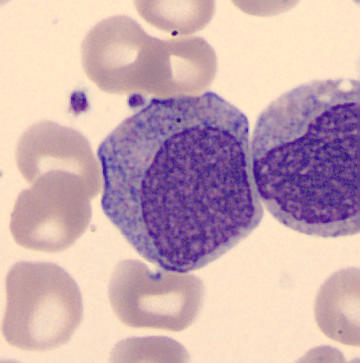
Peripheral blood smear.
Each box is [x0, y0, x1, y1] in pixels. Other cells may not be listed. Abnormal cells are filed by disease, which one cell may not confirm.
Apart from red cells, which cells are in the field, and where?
Monocyte: [95, 91, 260, 275]
Lymphocyte: [231, 63, 349, 250]